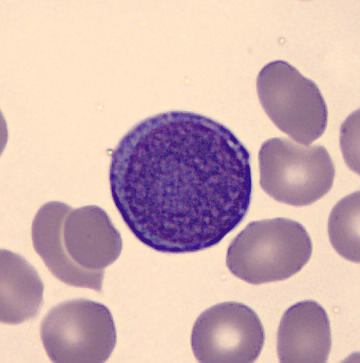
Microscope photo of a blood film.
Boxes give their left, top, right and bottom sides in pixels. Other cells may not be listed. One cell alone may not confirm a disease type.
Myeloblast: left=106, top=107, right=253, bottom=253